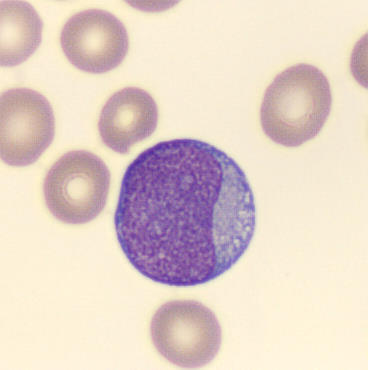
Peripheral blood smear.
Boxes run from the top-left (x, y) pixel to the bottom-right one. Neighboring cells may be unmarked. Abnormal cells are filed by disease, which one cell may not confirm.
Undifferentiated blast: (111, 135) to (258, 289)